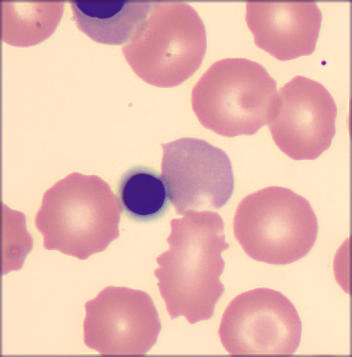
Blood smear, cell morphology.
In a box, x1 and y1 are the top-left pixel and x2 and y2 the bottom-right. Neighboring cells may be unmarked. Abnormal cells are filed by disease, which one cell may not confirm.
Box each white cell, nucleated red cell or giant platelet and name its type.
Erythroblast: x1=67 y1=1 x2=156 y2=45
Erythroblast: x1=106 y1=133 x2=162 y2=228